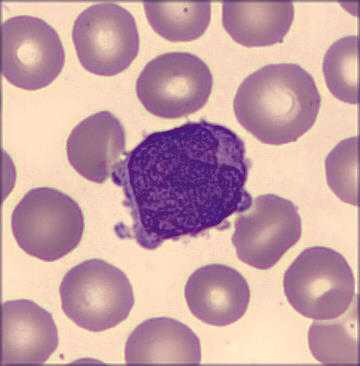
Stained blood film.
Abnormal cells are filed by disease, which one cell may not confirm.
Acute promyelocytic leukemia (AML-M3) cell.